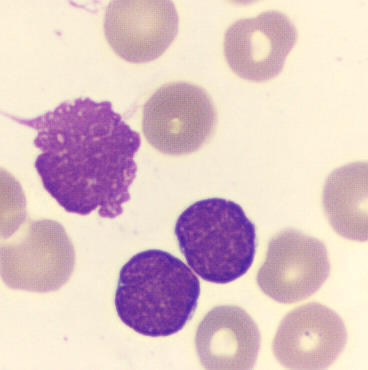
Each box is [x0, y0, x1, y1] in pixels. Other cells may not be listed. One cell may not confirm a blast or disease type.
Microscope photo of a blood film.
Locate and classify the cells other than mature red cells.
3 cells are marked: follicular lymphoma cell (2) and lysed cell (1).
Lysed cell: [22, 76, 129, 226]
Follicular lymphoma cell: [112, 247, 200, 335]
Follicular lymphoma cell: [172, 192, 259, 284]